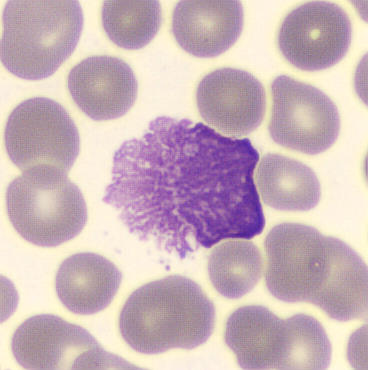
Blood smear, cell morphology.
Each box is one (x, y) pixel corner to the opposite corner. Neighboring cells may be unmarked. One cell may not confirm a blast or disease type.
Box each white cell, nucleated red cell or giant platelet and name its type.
Lysed cell: (103, 114) to (265, 260)